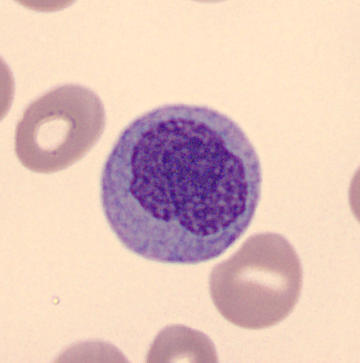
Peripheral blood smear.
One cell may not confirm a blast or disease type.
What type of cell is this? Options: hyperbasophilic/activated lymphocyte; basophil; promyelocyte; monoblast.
This is a monoblast.